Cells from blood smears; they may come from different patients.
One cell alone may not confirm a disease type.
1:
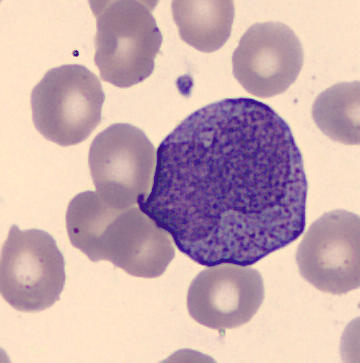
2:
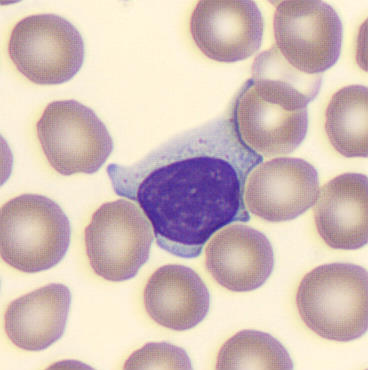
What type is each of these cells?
1: acute promyelocytic leukemia (AML-M3) cell
2: large granular lymphocyte